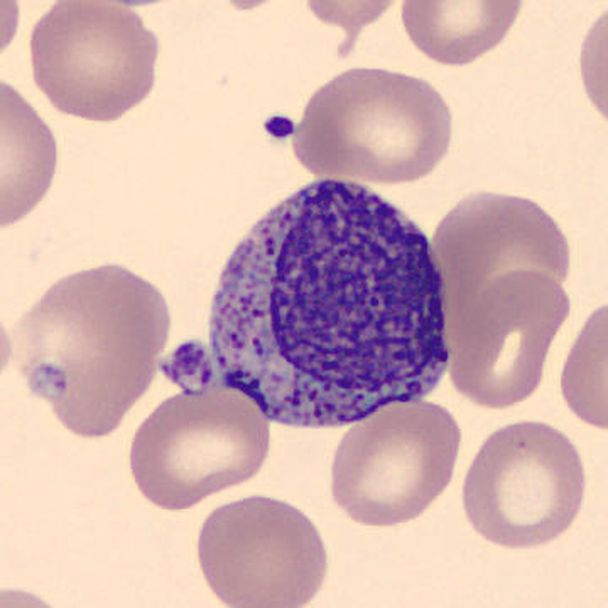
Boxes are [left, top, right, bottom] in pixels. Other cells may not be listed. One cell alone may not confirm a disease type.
Stained blood film.
[205, 176, 449, 429]: myelocyte